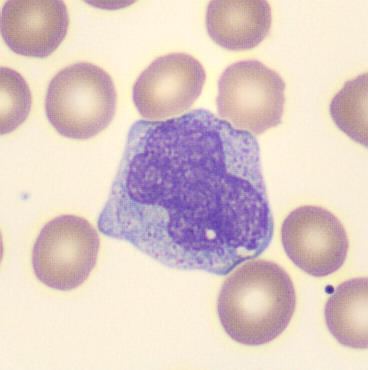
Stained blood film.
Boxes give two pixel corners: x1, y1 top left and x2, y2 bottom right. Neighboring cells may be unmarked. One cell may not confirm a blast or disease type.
Monocyte: x1=94 y1=104 x2=277 y2=277